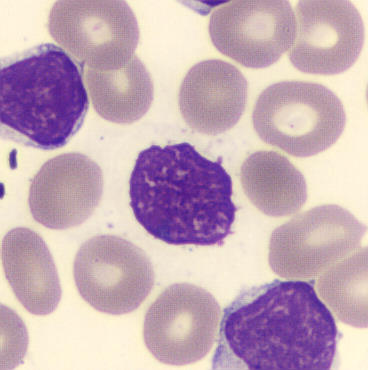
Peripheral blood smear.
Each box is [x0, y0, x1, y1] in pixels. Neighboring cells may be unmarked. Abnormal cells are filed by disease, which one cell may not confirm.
[2, 33, 75, 139]: chronic lymphocytic leukemia cell
[127, 137, 237, 250]: lysed cell
[213, 274, 307, 370]: chronic lymphocytic leukemia cell
3 cells are marked: chronic lymphocytic leukemia cell (2) and lysed cell (1).